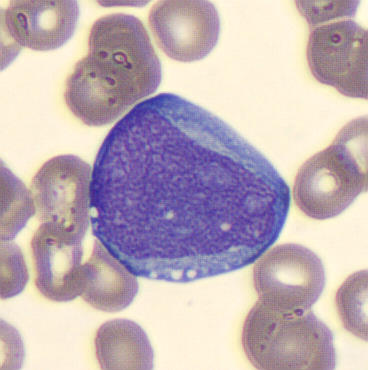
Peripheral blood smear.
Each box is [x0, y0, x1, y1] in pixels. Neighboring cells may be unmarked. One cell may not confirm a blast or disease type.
[87, 87, 290, 286]: monoblast